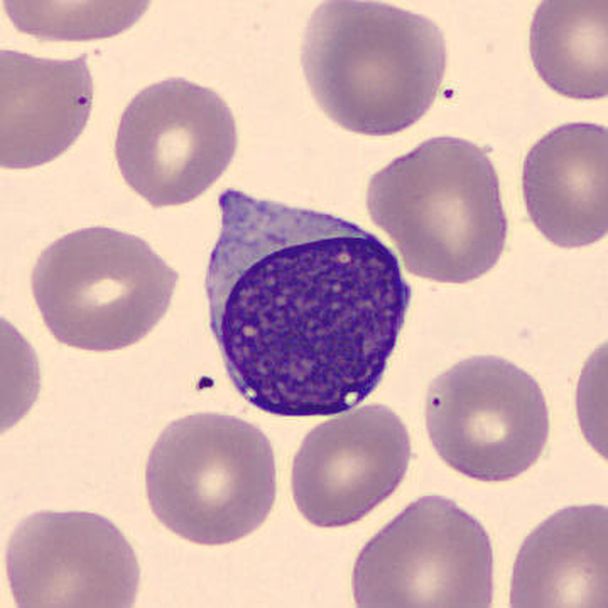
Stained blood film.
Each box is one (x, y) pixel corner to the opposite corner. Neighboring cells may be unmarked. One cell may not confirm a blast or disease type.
Marginal zone lymphoma cell: (204, 188) to (413, 419)